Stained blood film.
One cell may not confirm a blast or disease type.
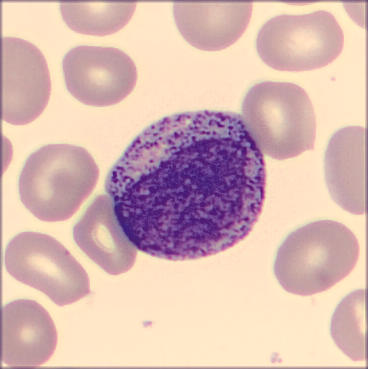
The cell is a myelocyte.